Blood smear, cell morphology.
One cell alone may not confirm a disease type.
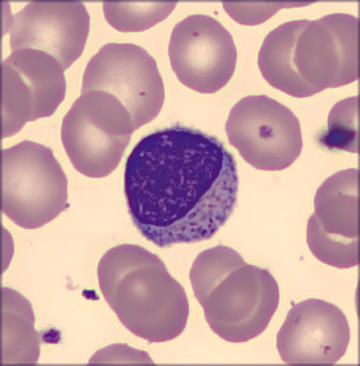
The cell is a large granular lymphocyte.